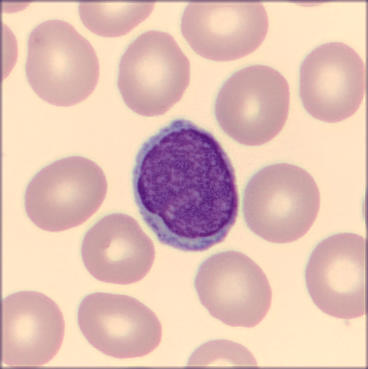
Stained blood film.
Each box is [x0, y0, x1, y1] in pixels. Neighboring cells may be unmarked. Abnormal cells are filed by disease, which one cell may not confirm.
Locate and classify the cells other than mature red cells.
Lymphocyte: [130, 117, 240, 253]